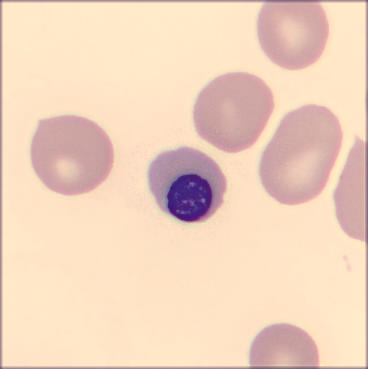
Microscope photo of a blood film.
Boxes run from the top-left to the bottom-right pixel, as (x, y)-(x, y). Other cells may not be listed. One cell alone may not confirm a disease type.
Erythroblast: (145, 147)-(228, 222)